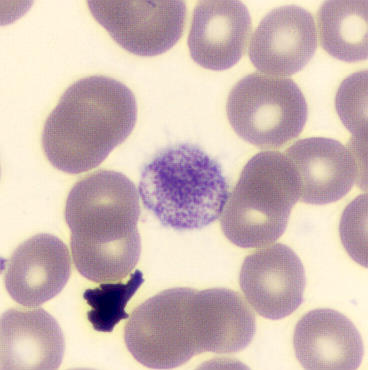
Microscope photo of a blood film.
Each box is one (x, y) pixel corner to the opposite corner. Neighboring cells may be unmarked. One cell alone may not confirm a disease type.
Giant platelet: (137, 142) to (231, 232)